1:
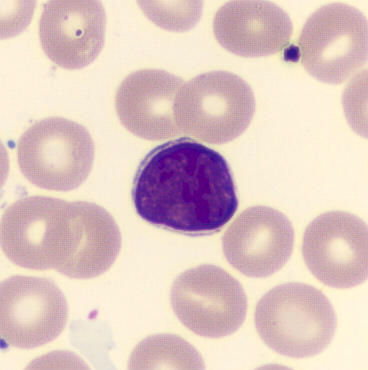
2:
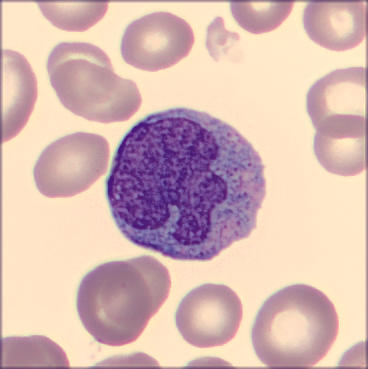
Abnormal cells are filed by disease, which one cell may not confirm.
Separate pictures from peripheral blood smears.
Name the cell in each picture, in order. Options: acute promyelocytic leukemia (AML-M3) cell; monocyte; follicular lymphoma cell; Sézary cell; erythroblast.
1: follicular lymphoma cell
2: monocyte